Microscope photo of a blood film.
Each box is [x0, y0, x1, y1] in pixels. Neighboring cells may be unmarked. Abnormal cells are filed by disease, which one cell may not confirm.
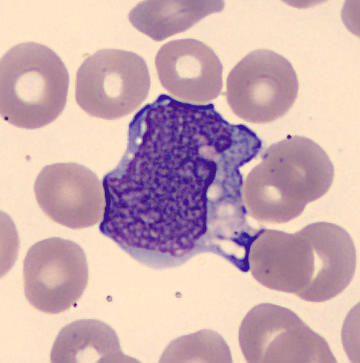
[96, 94, 258, 271]: myeloblast